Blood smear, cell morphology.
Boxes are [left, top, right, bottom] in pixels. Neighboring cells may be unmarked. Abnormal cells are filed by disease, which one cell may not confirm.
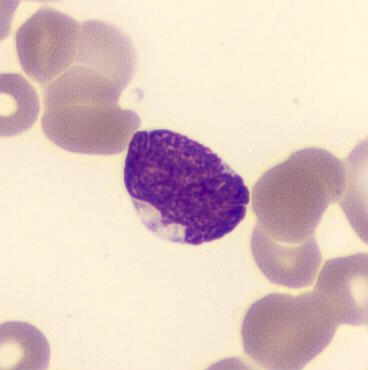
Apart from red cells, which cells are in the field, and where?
Myeloblast: [121, 126, 249, 248]